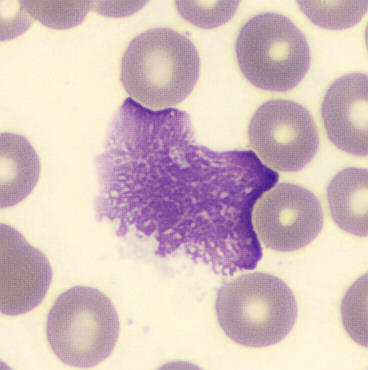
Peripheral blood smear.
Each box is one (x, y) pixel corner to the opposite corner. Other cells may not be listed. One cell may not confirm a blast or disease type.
(90, 98) to (278, 282): lysed cell